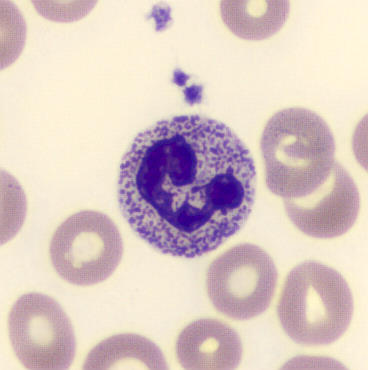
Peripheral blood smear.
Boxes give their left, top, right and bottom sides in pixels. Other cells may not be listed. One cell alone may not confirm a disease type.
left=115, top=113, right=259, bottom=262: neutrophil